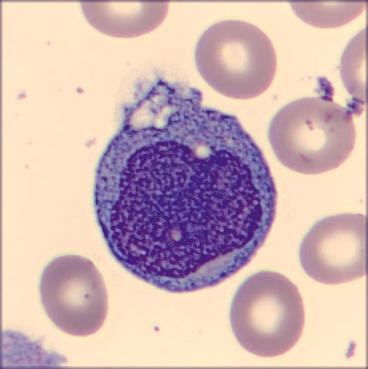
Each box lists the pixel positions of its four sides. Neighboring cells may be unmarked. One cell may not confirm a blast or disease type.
Stained blood film.
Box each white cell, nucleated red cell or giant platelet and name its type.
Lysed cell: left=1, top=327, right=78, bottom=366
Monoblast: left=89, top=77, right=274, bottom=297